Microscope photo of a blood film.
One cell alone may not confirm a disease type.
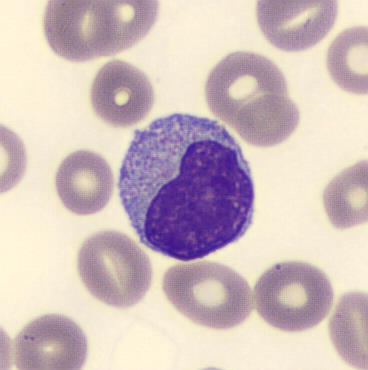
The cell is a large granular lymphocyte.